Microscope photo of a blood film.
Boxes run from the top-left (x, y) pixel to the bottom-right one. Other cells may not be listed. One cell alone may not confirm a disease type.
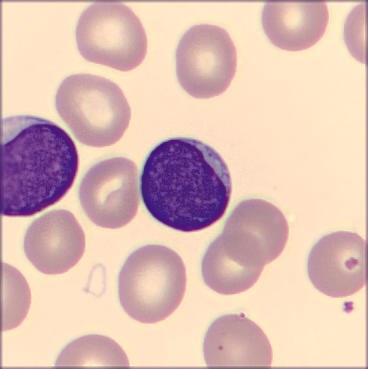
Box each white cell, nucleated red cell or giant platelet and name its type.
Chronic lymphocytic leukemia cell: (0, 102) to (98, 218)
Chronic lymphocytic leukemia cell: (139, 134) to (232, 232)